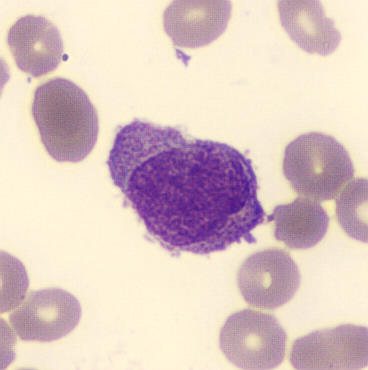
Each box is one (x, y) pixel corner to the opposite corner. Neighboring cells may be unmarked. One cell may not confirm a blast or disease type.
Microscope photo of a blood film.
Acute promyelocytic leukemia (AML-M3) cell: (105, 119) to (264, 260)